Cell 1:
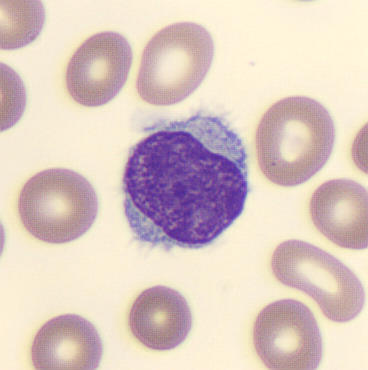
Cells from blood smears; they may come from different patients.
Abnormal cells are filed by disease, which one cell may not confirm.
Lymphocyte.
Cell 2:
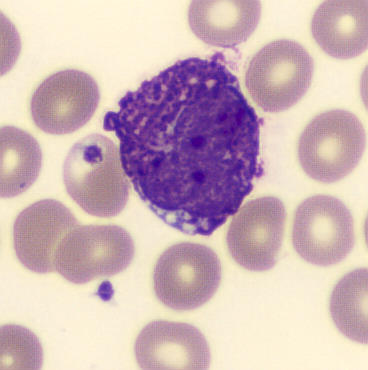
Basophil.
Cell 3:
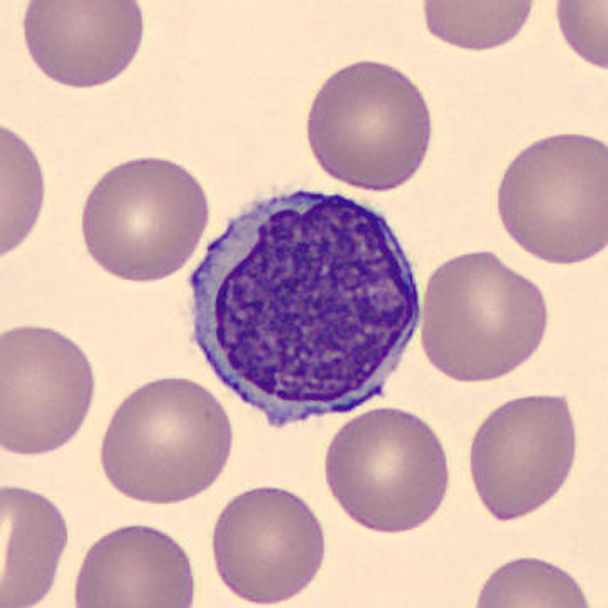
Marginal zone lymphoma cell.